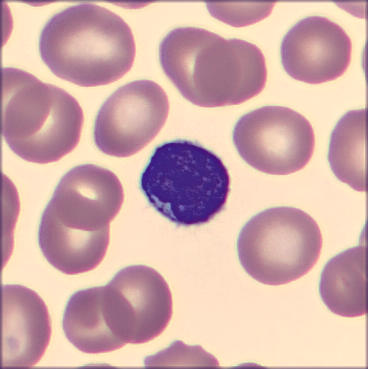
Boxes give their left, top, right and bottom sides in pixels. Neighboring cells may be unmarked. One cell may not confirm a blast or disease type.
Peripheral blood smear.
Lymphocyte: left=138, top=136, right=230, bottom=227